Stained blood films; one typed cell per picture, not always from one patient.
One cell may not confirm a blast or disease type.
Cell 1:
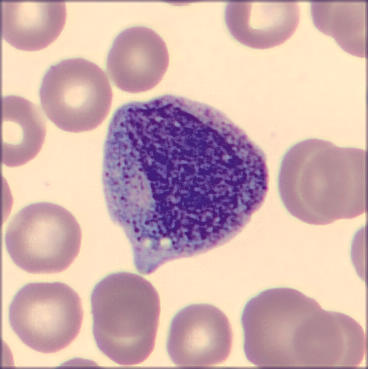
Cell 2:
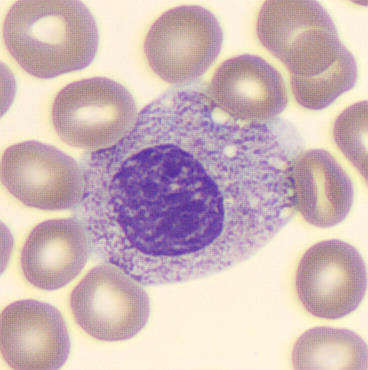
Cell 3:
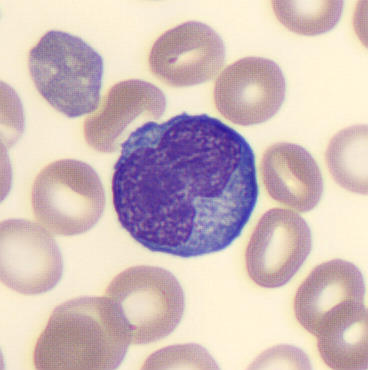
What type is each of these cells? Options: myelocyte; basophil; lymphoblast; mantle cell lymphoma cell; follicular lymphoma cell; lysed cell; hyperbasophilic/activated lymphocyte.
Cell 1: myelocyte
Cell 2: myelocyte
Cell 3: hyperbasophilic/activated lymphocyte